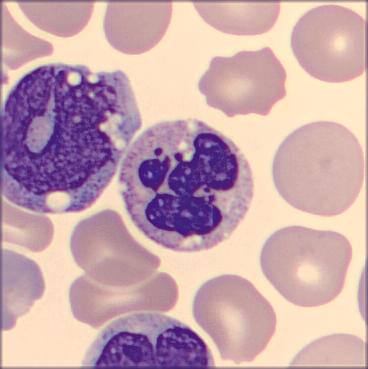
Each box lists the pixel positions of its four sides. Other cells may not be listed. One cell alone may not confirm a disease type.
Peripheral blood smear.
Monocyte: left=0, top=53, right=115, bottom=203
Neutrophil: left=119, top=116, right=256, bottom=256